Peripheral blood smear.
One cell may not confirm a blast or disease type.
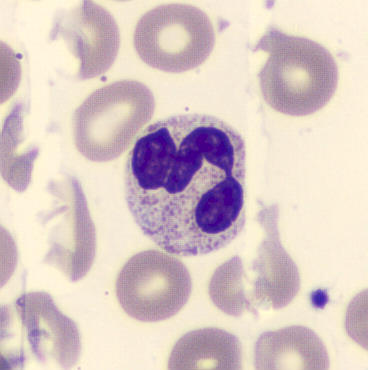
Neutrophil.